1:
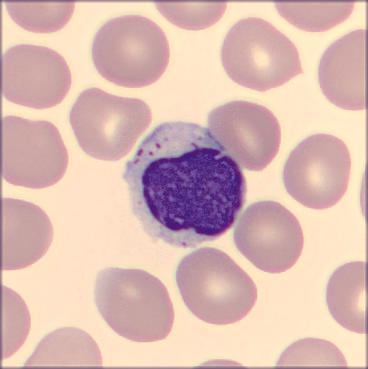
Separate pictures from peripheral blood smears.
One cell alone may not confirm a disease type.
Large granular lymphocyte.
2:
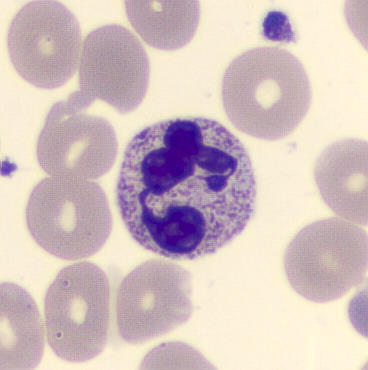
Neutrophil.
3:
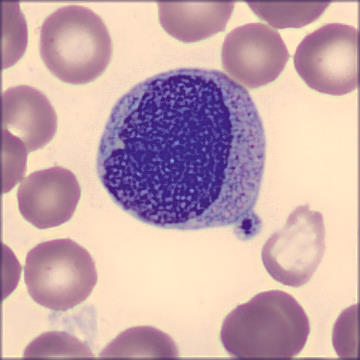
Acute promyelocytic leukemia (AML-M3) cell.
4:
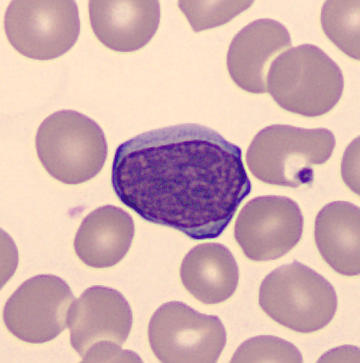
Lymphocyte.